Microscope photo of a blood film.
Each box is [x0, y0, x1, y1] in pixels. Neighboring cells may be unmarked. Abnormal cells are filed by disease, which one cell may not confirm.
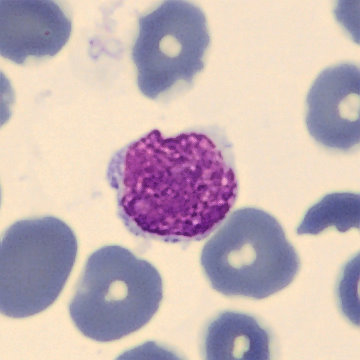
Chronic lymphocytic leukemia cell: [105, 125, 238, 245]